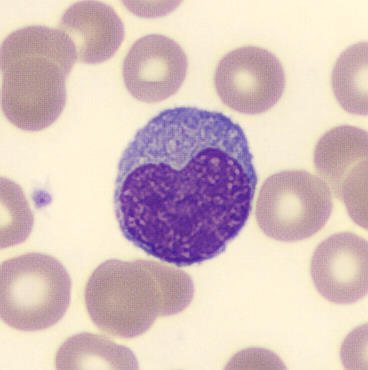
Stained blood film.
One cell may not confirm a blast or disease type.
The cell is a hyperbasophilic/activated lymphocyte.